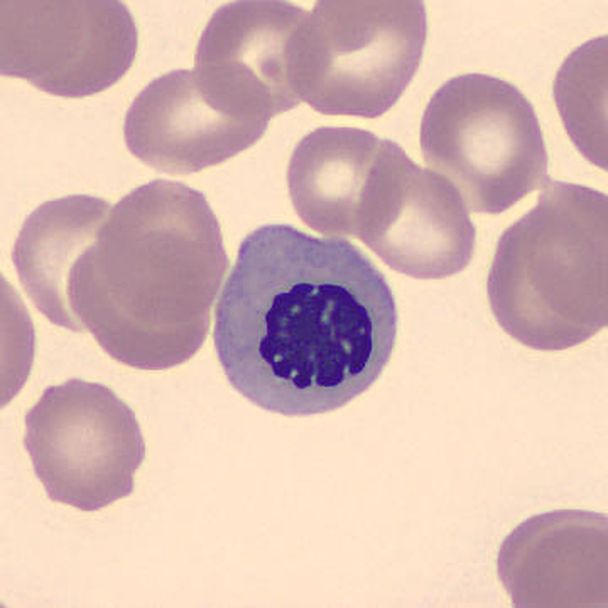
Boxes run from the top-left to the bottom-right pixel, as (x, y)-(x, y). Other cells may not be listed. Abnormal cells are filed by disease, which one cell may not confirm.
Stained blood film.
Erythroblast: (214, 223)-(399, 421)